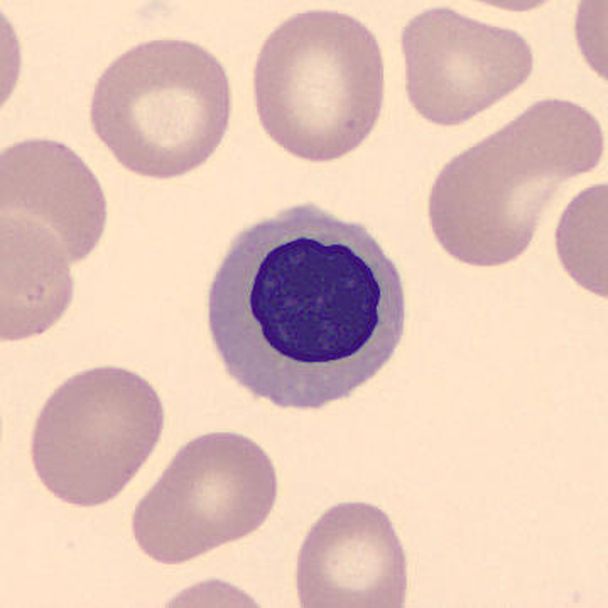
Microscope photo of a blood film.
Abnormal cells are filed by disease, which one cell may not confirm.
This is an erythroblast.